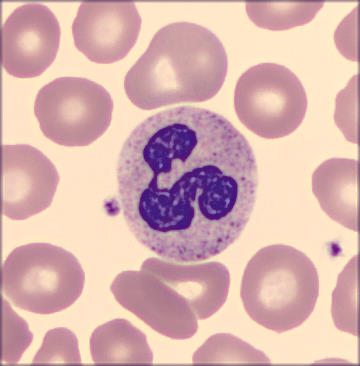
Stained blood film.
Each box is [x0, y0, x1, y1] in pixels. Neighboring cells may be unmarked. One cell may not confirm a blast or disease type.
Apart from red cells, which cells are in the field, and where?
Neutrophil: [115, 104, 258, 263]